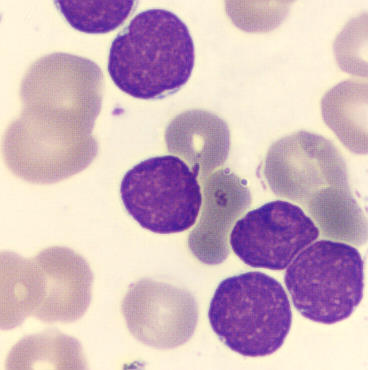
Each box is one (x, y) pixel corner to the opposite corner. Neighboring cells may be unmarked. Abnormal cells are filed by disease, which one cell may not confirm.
Stained blood film.
5 cells are marked: follicular lymphoma cell (5).
(106, 6) to (198, 101): follicular lymphoma cell
(117, 154) to (202, 235): follicular lymphoma cell
(181, 246) to (307, 360): follicular lymphoma cell
(229, 199) to (316, 270): follicular lymphoma cell
(283, 239) to (364, 324): follicular lymphoma cell